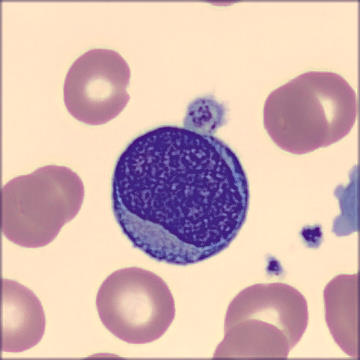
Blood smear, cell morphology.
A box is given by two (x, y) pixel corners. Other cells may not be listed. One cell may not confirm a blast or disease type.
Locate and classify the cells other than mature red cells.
Myeloblast: (109, 122)-(251, 267)
Lysed cell: (332, 152)-(358, 238)